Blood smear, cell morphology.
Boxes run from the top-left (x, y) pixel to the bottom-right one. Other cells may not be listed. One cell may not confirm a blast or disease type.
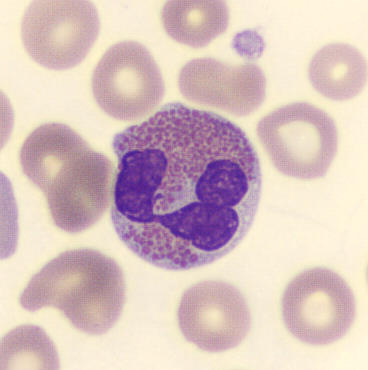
Eosinophil: (108, 102) to (265, 273)